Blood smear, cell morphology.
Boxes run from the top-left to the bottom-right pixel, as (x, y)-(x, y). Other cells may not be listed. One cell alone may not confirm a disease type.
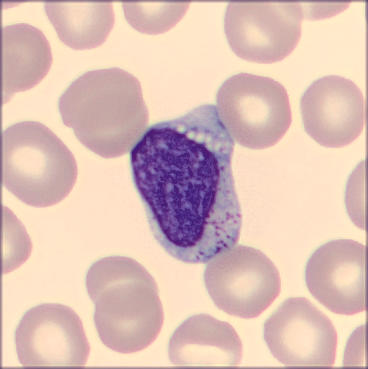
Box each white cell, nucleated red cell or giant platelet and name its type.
Large granular lymphocyte: (128, 104)-(243, 265)